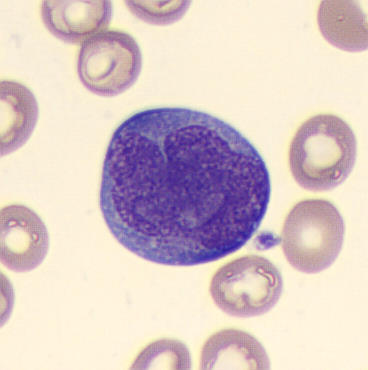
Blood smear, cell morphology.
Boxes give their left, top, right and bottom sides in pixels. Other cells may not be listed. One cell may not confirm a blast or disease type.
Acute promyelocytic leukemia (AML-M3) cell: left=95, top=102, right=272, bottom=270